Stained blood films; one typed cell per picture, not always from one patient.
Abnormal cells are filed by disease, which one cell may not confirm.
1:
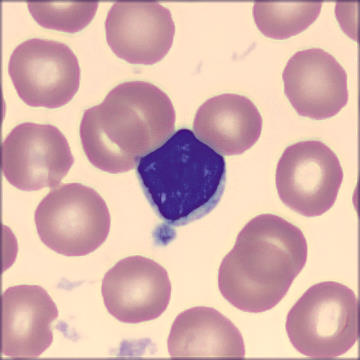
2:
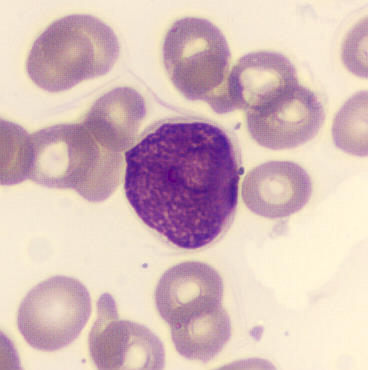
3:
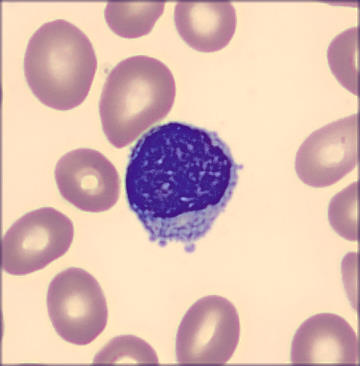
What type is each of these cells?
1: chronic lymphocytic leukemia cell
2: lymphoblast
3: lymphocyte